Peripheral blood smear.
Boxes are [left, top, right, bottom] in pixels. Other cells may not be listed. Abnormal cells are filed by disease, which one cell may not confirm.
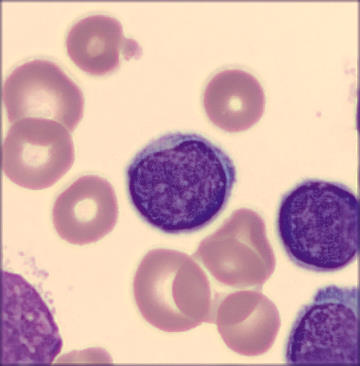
Chronic lymphocytic leukemia cell: [124, 130, 237, 236]
Chronic lymphocytic leukemia cell: [275, 177, 358, 273]